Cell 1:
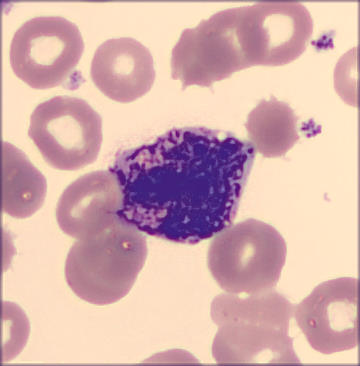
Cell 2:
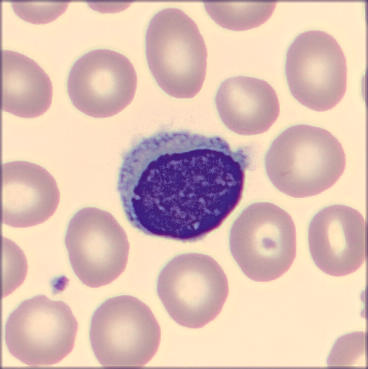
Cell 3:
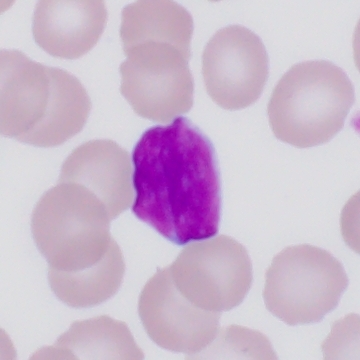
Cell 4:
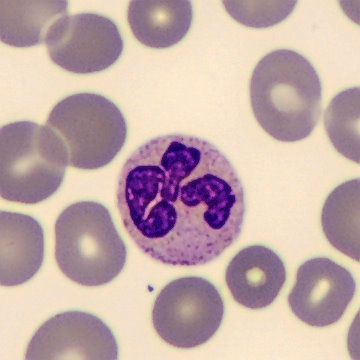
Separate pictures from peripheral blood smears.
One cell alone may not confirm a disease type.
Cell 1: basophil
Cell 2: chronic lymphocytic leukemia cell
Cell 3: follicular lymphoma cell
Cell 4: neutrophil